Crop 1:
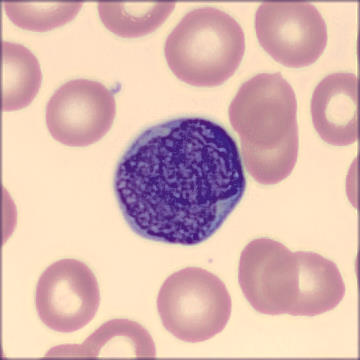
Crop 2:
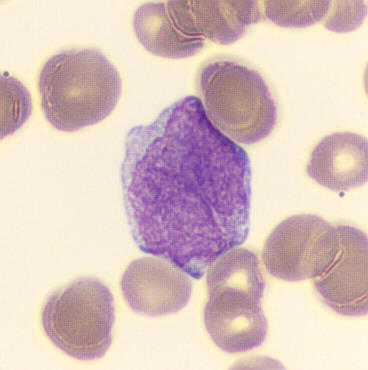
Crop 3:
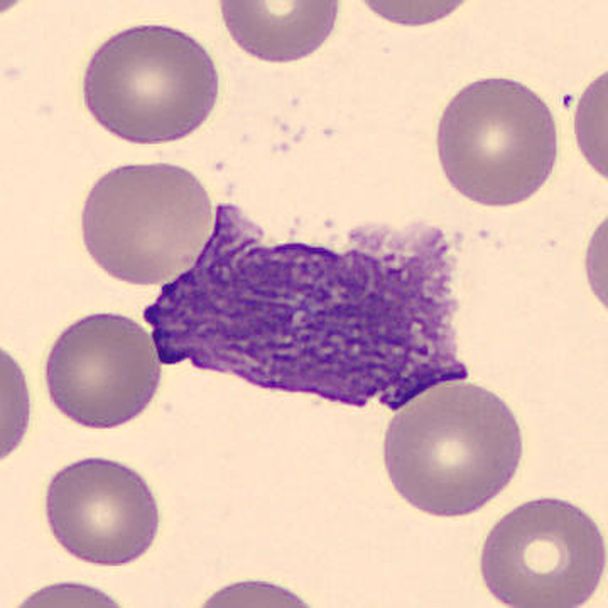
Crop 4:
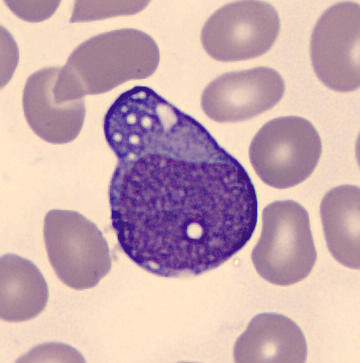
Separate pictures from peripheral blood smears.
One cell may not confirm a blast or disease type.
Crop 1: undifferentiated blast
Crop 2: acute promyelocytic leukemia (AML-M3) cell
Crop 3: lysed cell
Crop 4: myeloblast